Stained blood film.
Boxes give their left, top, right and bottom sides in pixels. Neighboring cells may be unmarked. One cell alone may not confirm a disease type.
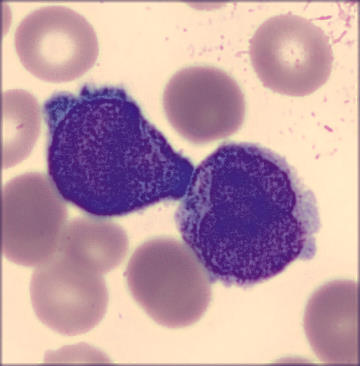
left=40, top=82, right=189, bottom=219: acute promyelocytic leukemia (AML-M3) cell
left=173, top=139, right=319, bottom=289: acute promyelocytic leukemia (AML-M3) cell